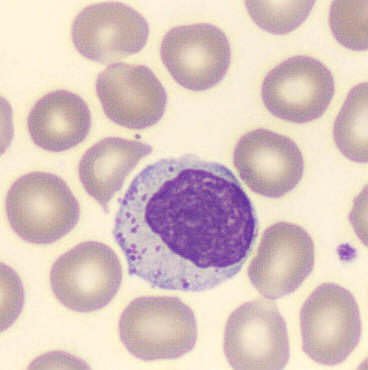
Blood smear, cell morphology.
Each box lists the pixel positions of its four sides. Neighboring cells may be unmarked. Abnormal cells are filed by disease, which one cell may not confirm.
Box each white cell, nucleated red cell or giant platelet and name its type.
Large granular lymphocyte: left=111, top=151, right=260, bottom=295